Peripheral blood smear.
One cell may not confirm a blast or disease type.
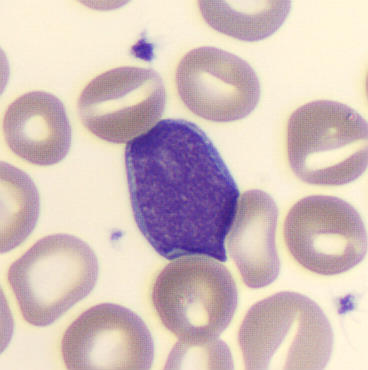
Cell type: undifferentiated blast.